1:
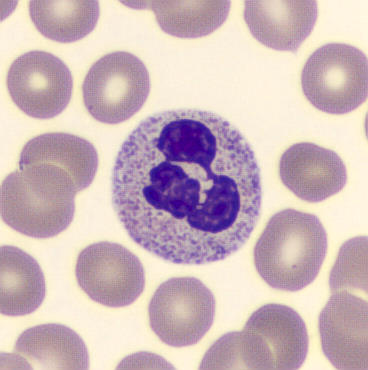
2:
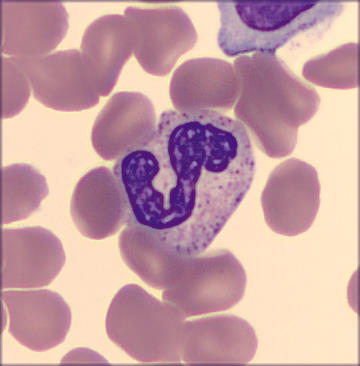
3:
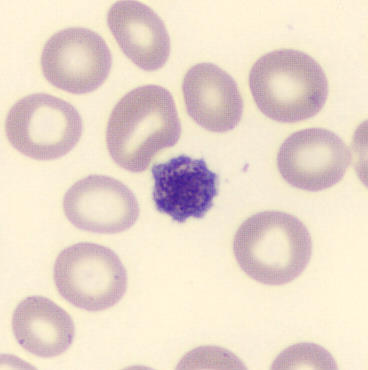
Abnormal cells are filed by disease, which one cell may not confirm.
Cells from blood smears; they may come from different patients.
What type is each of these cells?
1: neutrophil
2: neutrophil
3: giant platelet